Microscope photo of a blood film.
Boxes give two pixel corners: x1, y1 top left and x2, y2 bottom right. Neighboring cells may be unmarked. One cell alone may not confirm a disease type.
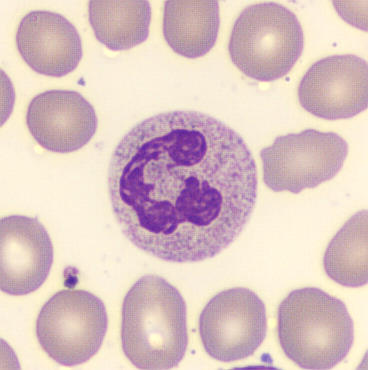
Neutrophil: x1=104 y1=107 x2=258 y2=266